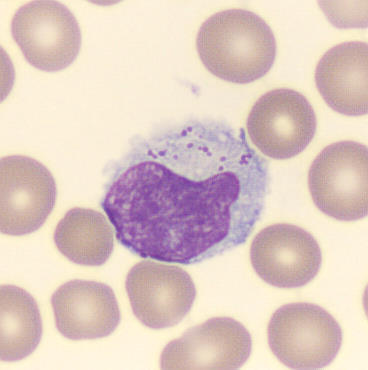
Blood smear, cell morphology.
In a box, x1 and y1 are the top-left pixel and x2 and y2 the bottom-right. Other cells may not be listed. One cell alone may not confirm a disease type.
x1=98 y1=117 x2=268 y2=267: large granular lymphocyte